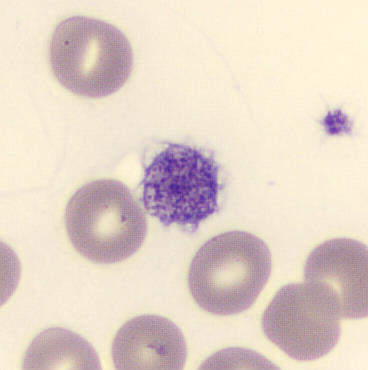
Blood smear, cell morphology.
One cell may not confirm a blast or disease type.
Cell type: giant platelet.